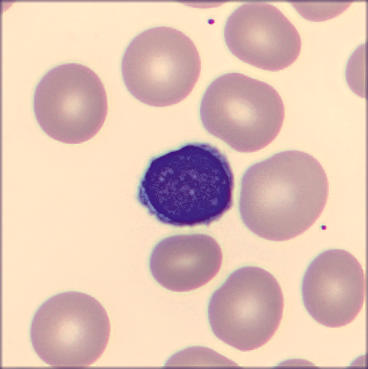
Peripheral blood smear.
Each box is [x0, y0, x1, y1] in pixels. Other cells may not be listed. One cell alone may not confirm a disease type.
Lymphocyte: [136, 139, 233, 227]